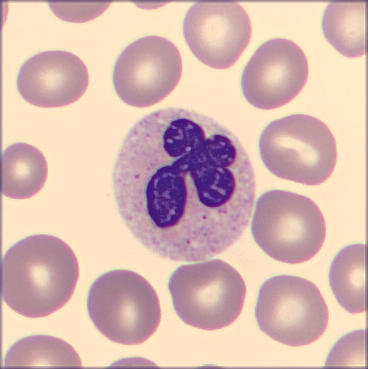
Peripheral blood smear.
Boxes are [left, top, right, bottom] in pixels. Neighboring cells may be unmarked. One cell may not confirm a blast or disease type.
[111, 105, 255, 262]: neutrophil